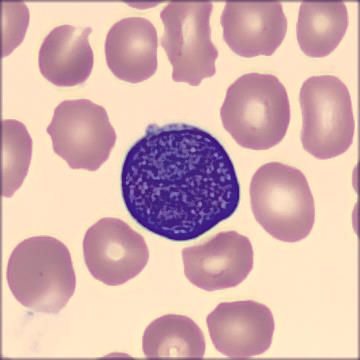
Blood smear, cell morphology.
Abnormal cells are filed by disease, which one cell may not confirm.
Classified as a lymphoblast.